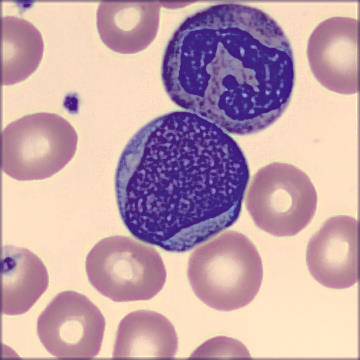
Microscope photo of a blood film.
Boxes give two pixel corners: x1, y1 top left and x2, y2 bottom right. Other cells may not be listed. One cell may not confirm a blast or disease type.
Myeloblast: x1=112 y1=111 x2=251 y2=254